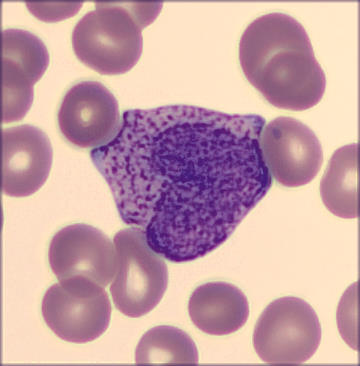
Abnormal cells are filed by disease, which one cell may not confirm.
Microscope photo of a blood film.
Cell type: acute promyelocytic leukemia (AML-M3) cell.